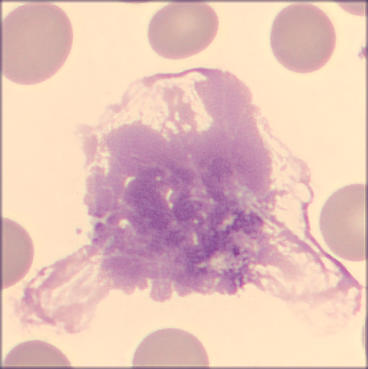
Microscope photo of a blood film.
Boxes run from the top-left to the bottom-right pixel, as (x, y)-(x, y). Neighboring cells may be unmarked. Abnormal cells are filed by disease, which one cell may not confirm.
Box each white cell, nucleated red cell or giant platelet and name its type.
Lysed cell: (85, 70)-(273, 302)